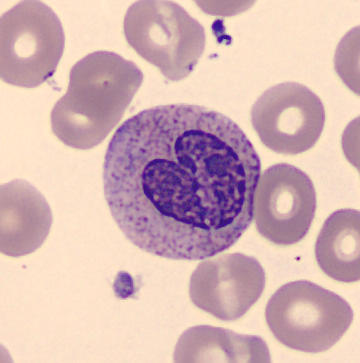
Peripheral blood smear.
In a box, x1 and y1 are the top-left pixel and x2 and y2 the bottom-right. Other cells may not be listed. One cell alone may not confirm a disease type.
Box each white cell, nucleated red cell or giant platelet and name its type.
Metamyelocyte: x1=100 y1=102 x2=263 y2=262